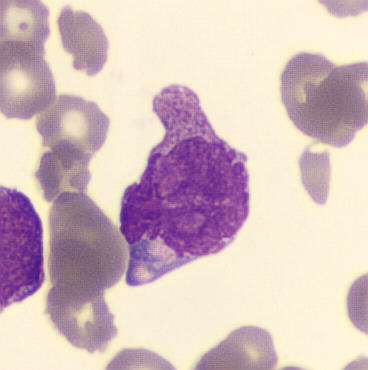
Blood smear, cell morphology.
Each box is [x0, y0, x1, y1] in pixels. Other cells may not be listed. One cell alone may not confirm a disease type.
Acute promyelocytic leukemia (AML-M3) cell: [117, 85, 254, 289]